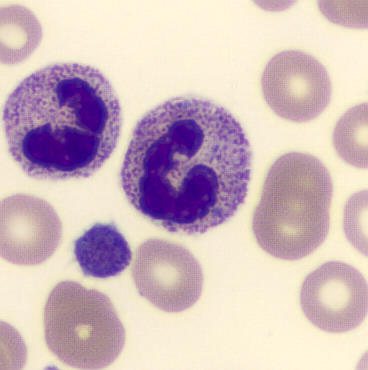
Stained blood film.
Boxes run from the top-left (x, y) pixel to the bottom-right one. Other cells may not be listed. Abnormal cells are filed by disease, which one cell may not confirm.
Neutrophil: (118, 92) to (255, 238)